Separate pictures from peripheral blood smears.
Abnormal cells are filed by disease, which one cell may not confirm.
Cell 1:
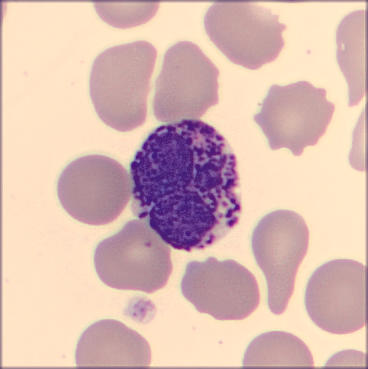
Basophil.
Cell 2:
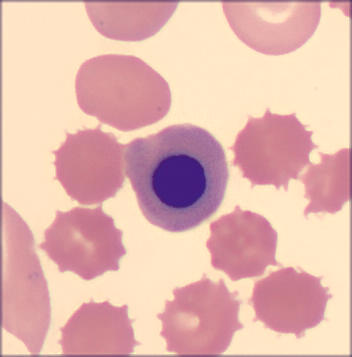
Erythroblast.
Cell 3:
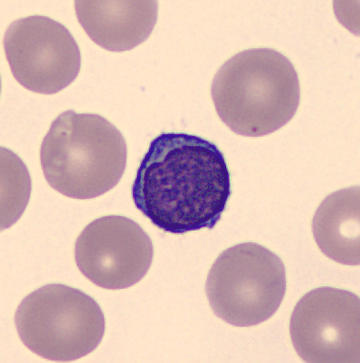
Chronic lymphocytic leukemia cell.
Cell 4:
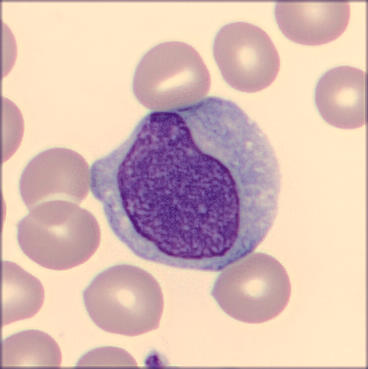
Hyperbasophilic/activated lymphocyte.
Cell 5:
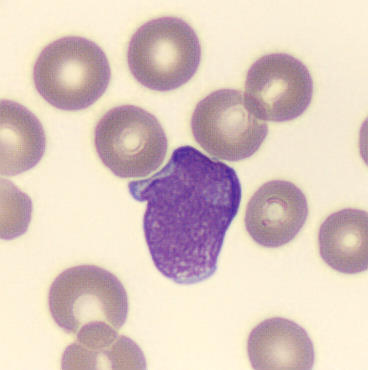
Undifferentiated blast.
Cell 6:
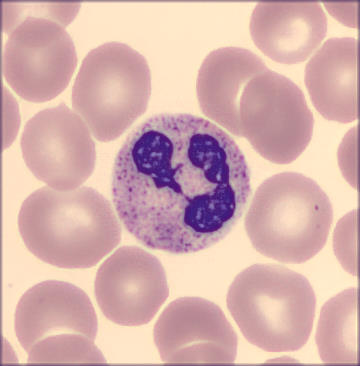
Neutrophil.
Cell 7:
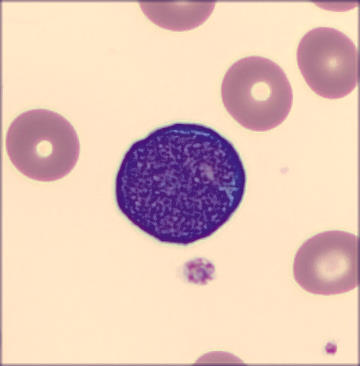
Lymphoblast.
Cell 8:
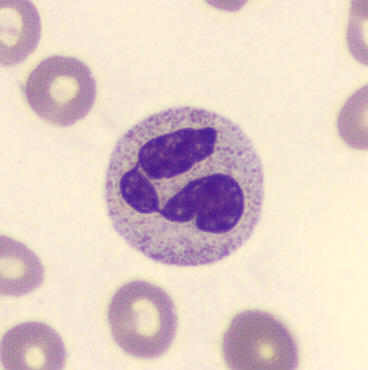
Neutrophil.